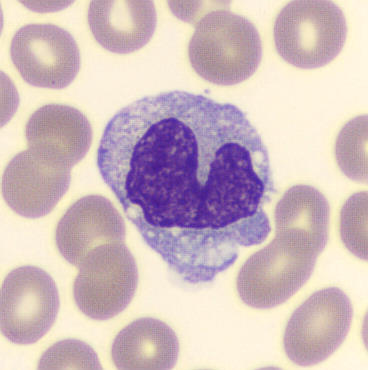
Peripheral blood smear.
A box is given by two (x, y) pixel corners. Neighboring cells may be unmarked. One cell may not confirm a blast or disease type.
Monocyte: (99, 86)-(273, 288)